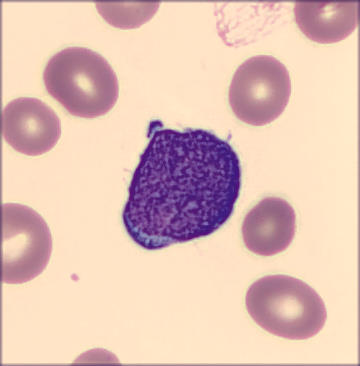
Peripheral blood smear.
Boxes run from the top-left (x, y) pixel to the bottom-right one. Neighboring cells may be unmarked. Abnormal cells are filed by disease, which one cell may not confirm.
Lymphoblast: (120, 122) to (243, 249)